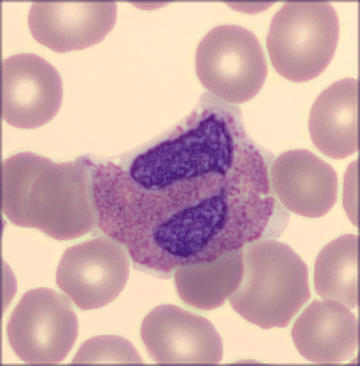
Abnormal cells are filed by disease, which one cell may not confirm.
Stained blood film.
The cell is an eosinophil.